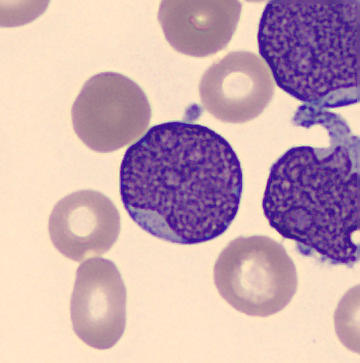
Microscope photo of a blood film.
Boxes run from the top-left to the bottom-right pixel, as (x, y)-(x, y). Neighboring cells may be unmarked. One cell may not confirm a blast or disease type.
3 cells are marked: lymphoblast (2) and myeloblast (1).
(118, 119)-(245, 247): myeloblast
(241, 7)-(345, 125): lymphoblast
(253, 135)-(352, 260): lymphoblast